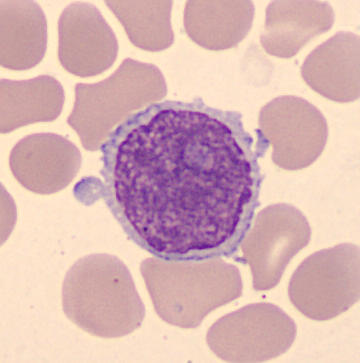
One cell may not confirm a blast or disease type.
Blood smear, cell morphology.
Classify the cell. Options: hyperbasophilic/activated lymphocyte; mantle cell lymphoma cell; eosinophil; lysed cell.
This is a mantle cell lymphoma cell.